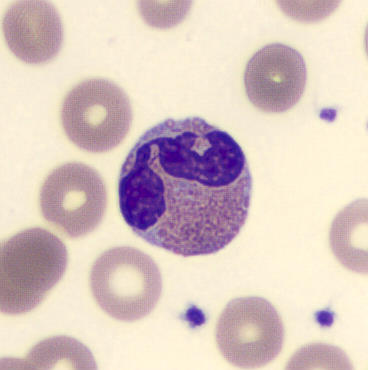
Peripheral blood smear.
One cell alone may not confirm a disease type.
The cell is an eosinophil.